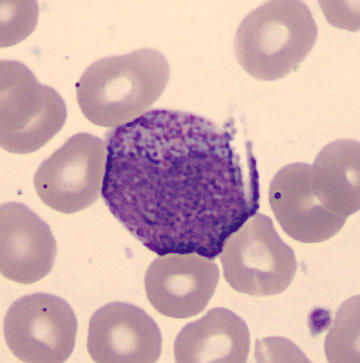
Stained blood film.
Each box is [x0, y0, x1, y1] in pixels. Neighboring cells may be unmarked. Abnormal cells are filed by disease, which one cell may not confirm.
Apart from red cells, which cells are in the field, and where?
Promyelocyte: [98, 106, 254, 260]